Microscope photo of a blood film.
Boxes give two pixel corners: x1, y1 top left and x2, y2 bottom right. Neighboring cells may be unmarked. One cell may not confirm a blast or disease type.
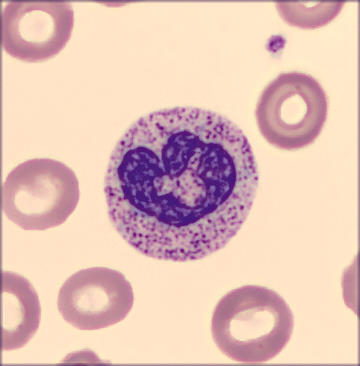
x1=102 y1=105 x2=259 y2=263: neutrophil